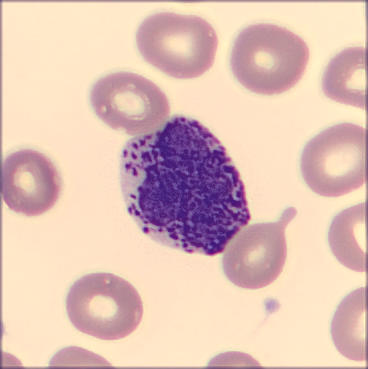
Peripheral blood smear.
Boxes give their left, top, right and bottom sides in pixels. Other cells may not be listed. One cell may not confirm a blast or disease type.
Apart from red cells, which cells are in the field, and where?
Basophil: left=117, top=114, right=252, bottom=258